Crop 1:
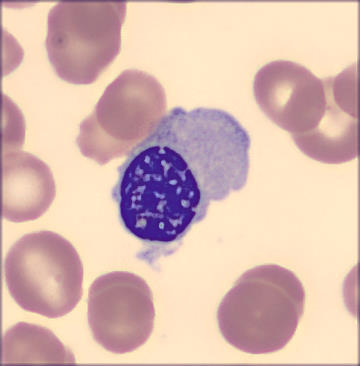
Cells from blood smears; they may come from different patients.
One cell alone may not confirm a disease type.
Erythroblast.
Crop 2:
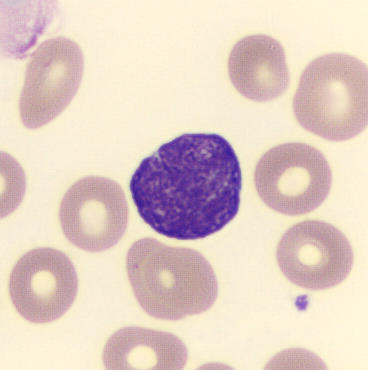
Mantle cell lymphoma cell.
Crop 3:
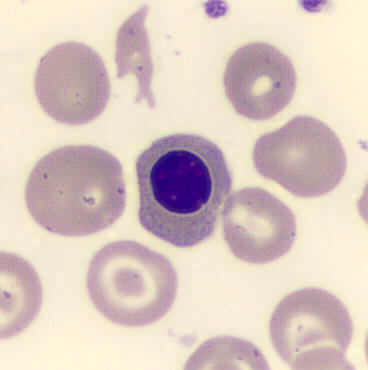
Erythroblast.